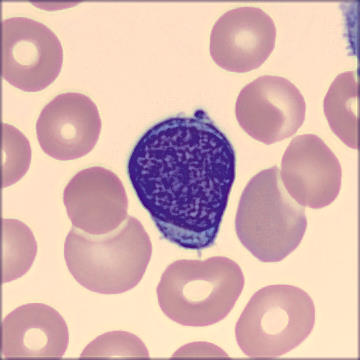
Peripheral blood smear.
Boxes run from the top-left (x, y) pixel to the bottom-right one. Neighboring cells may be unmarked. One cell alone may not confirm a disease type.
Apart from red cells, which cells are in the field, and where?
Lymphoblast: (126, 106) to (237, 249)